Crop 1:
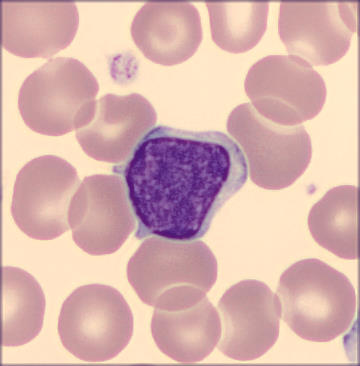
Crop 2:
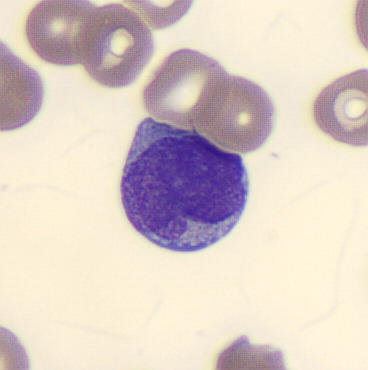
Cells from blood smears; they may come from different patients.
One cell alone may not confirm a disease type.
Crop 1: chronic lymphocytic leukemia cell
Crop 2: myeloblast